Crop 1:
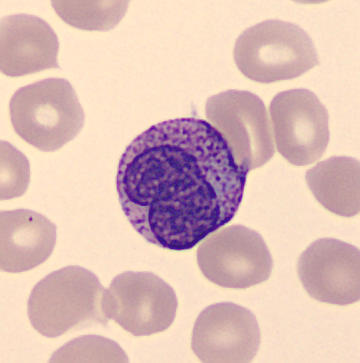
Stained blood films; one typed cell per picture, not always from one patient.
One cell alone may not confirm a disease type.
Metamyelocyte.
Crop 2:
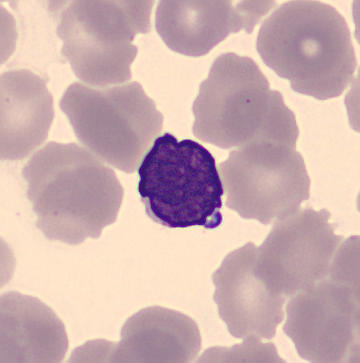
Follicular lymphoma cell.
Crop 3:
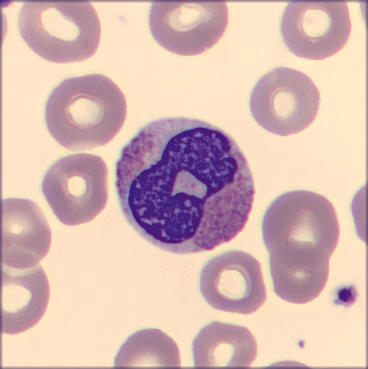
Eosinophil.